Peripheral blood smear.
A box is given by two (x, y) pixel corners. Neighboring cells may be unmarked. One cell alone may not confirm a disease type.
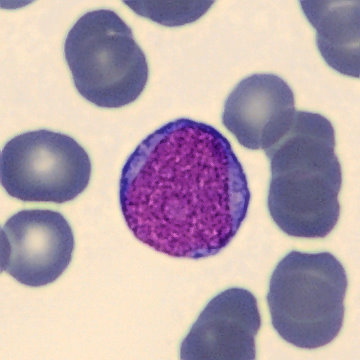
(115, 116)-(251, 261): undifferentiated blast